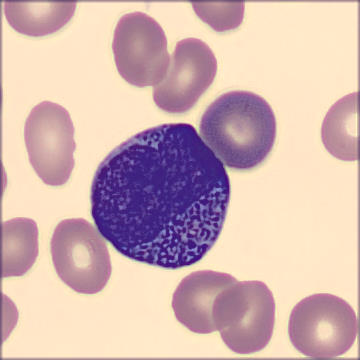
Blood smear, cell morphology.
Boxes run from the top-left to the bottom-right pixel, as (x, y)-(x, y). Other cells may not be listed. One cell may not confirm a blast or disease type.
(87, 120)-(232, 269): acute promyelocytic leukemia (AML-M3) cell